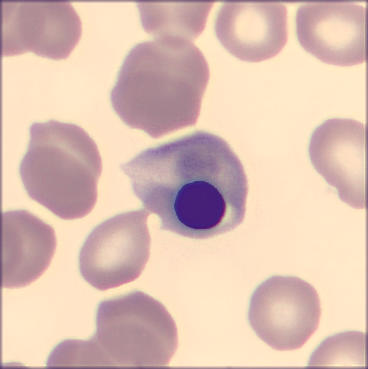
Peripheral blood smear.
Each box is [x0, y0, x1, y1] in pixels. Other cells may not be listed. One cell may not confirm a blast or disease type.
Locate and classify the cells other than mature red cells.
Erythroblast: [122, 130, 249, 240]